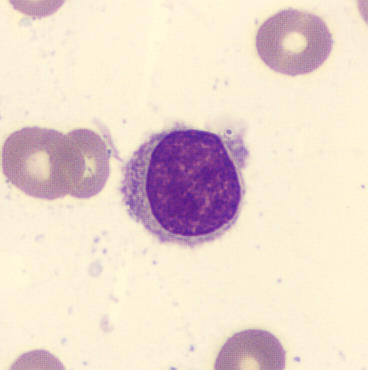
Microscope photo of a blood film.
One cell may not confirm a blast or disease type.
This is a lymphocyte.